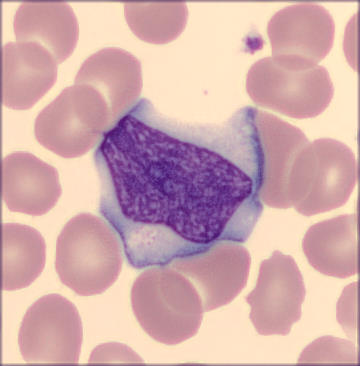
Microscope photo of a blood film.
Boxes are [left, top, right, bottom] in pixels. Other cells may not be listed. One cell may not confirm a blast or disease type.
Hyperbasophilic/activated lymphocyte: [94, 101, 261, 269]